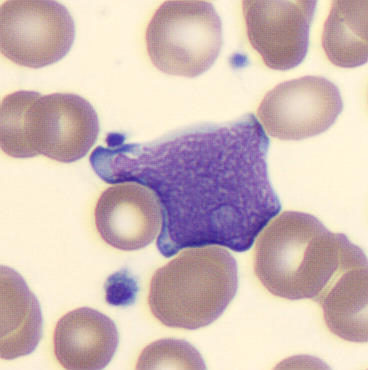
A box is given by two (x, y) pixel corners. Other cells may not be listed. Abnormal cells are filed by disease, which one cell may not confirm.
Peripheral blood smear.
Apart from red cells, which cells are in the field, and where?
Undifferentiated blast: (140, 113)-(282, 262)